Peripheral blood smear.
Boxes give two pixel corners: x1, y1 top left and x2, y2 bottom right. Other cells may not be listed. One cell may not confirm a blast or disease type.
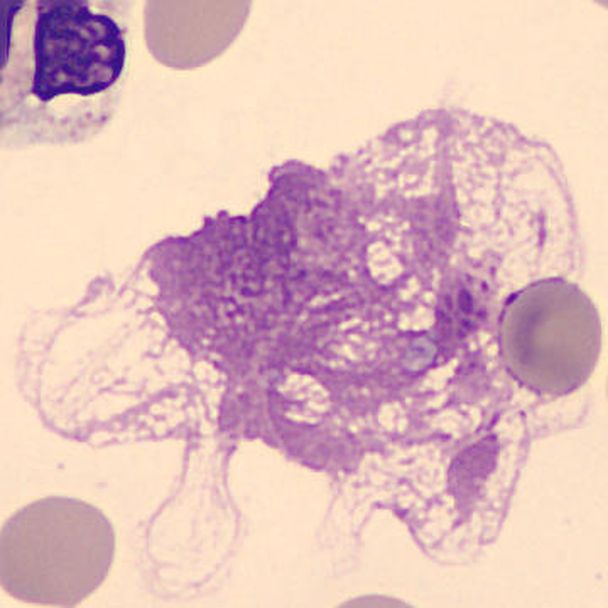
x1=39 y1=102 x2=593 y2=585: lysed cell